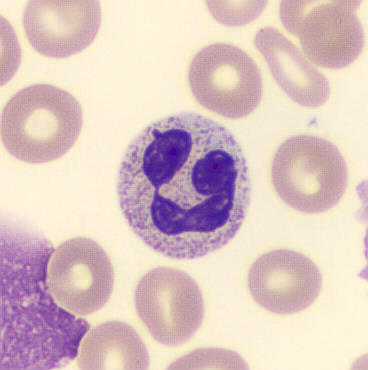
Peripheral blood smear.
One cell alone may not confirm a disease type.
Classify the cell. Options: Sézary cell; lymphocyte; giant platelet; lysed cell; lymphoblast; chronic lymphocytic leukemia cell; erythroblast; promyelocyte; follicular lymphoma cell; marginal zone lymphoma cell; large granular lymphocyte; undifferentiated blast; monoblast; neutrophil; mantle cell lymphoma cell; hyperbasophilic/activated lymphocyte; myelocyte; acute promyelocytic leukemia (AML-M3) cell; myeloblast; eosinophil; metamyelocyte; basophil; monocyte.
Neutrophil.